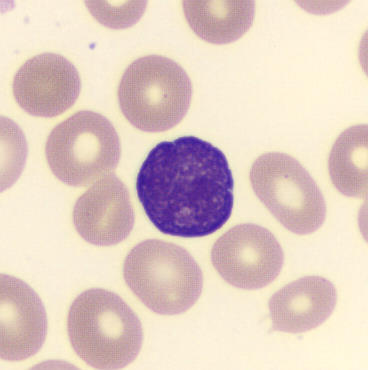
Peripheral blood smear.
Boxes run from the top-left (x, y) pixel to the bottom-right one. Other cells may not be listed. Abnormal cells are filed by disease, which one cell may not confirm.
(134, 133) to (237, 240): mantle cell lymphoma cell